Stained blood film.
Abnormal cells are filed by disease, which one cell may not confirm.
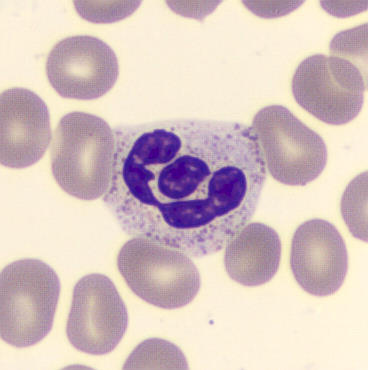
The cell is a neutrophil.